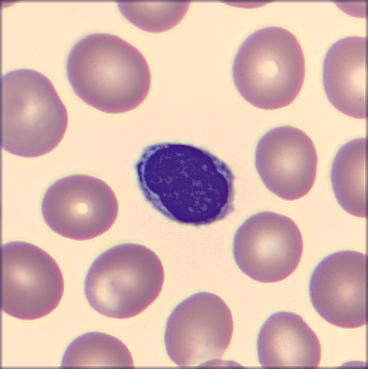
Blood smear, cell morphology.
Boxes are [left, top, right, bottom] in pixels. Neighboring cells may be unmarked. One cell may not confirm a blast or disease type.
Lymphocyte: [134, 139, 235, 226]